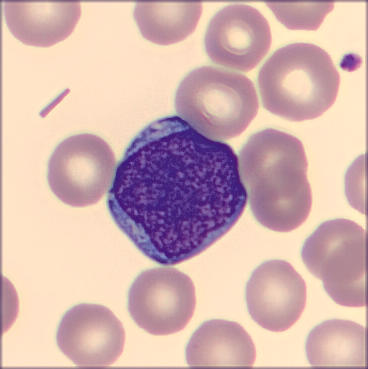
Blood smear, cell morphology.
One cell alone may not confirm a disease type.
Cell type: lymphoblast.